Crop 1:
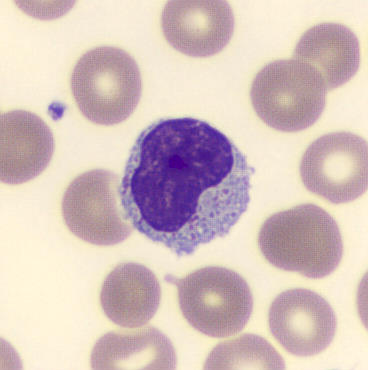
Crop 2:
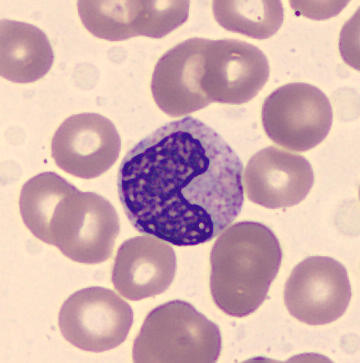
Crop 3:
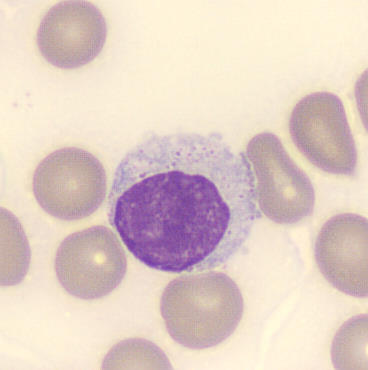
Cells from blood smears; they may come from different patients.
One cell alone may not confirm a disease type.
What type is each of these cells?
Crop 1: large granular lymphocyte
Crop 2: metamyelocyte
Crop 3: large granular lymphocyte